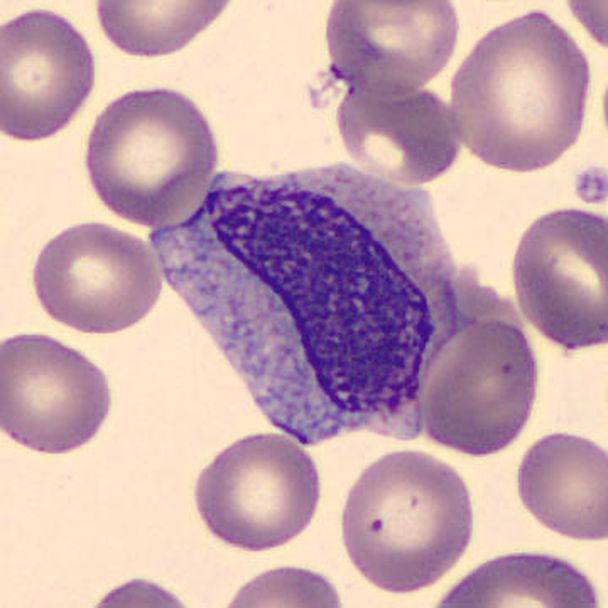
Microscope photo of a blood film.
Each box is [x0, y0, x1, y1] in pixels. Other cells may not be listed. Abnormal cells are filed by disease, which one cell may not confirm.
Myelocyte: [147, 161, 464, 450]